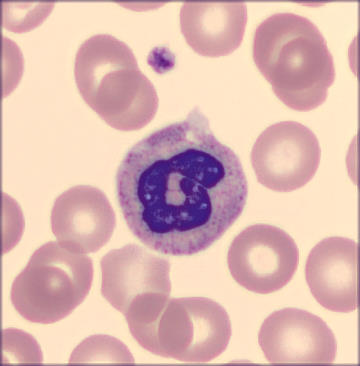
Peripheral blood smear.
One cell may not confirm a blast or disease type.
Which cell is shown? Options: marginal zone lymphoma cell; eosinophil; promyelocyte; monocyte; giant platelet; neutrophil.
This is a neutrophil.